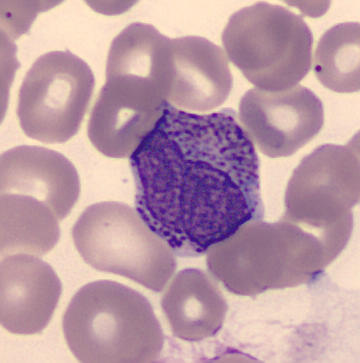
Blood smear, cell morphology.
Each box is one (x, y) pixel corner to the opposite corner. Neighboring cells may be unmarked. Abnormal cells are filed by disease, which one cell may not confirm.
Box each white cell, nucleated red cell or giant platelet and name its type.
Promyelocyte: (129, 102) to (261, 255)